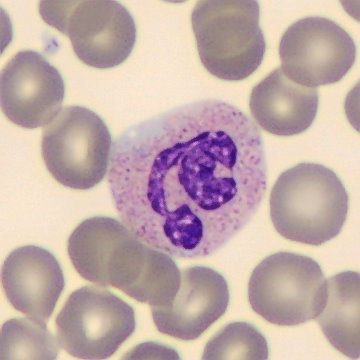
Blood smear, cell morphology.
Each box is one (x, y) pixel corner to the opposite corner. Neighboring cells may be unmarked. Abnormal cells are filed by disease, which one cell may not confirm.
Neutrophil: (107, 97) to (270, 262)